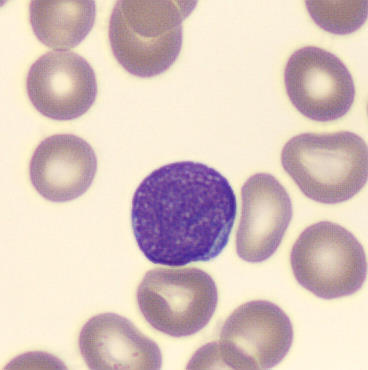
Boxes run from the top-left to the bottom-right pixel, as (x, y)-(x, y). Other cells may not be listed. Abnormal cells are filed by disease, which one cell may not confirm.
Microscope photo of a blood film.
(127, 156)-(242, 268): undifferentiated blast